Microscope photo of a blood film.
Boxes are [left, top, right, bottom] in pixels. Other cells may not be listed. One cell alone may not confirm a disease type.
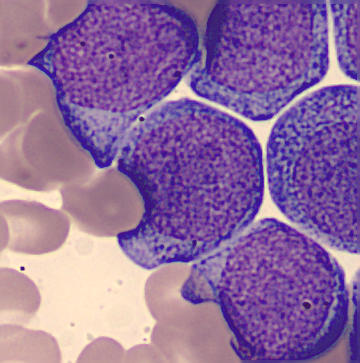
3 cells are marked: monoblast (3).
[117, 102, 262, 265]: monoblast
[203, 219, 348, 363]: monoblast
[263, 84, 360, 254]: monoblast